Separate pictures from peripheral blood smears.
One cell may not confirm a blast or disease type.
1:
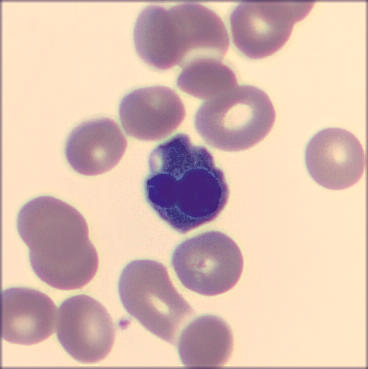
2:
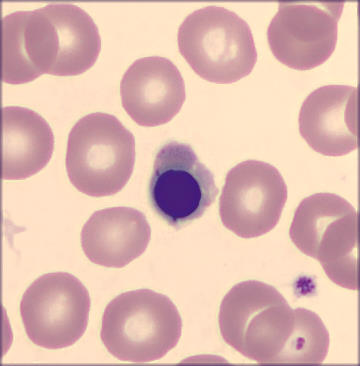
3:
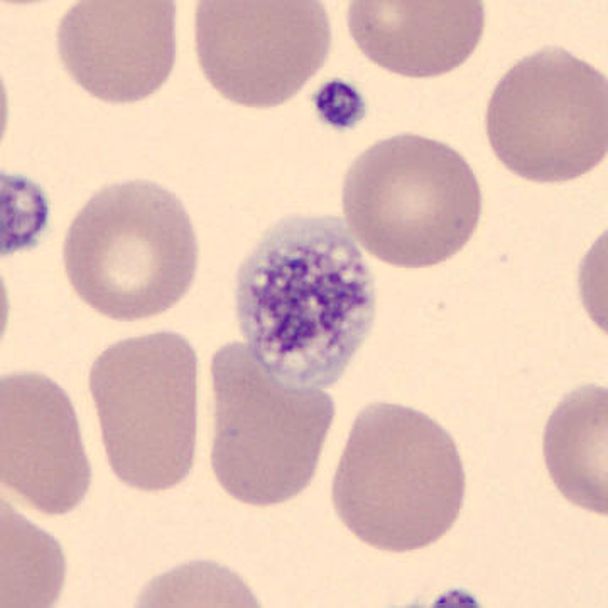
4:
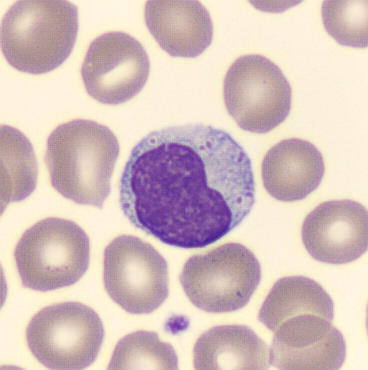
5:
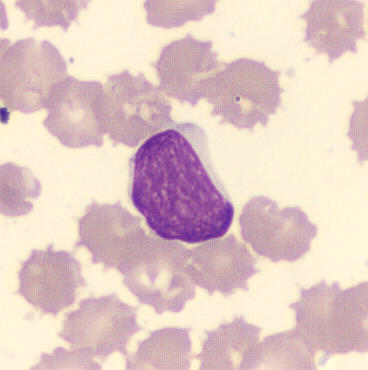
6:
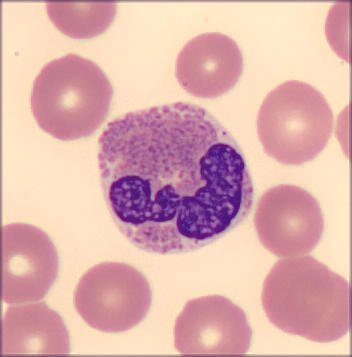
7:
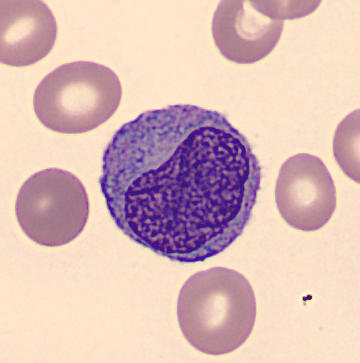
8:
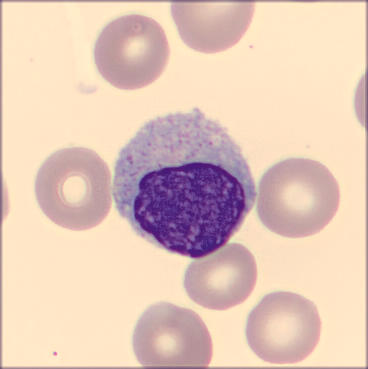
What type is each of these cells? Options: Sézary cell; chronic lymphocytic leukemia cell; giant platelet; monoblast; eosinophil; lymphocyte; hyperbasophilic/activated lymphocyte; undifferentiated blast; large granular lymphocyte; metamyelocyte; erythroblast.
1: erythroblast
2: erythroblast
3: giant platelet
4: large granular lymphocyte
5: undifferentiated blast
6: eosinophil
7: monoblast
8: large granular lymphocyte